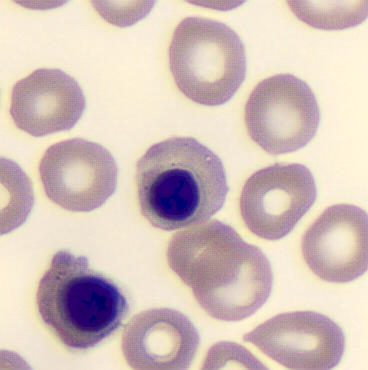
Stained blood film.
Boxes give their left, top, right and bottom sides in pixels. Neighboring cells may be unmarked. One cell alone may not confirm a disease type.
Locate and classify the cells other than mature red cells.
Erythroblast: left=36, top=248, right=129, bottom=353
Erythroblast: left=133, top=134, right=229, bottom=232